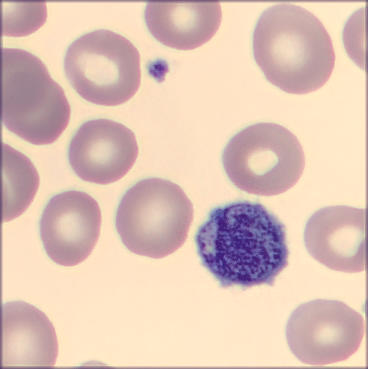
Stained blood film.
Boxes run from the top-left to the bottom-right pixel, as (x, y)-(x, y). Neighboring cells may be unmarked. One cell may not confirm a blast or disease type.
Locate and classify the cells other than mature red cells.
Giant platelet: (192, 199)-(291, 291)